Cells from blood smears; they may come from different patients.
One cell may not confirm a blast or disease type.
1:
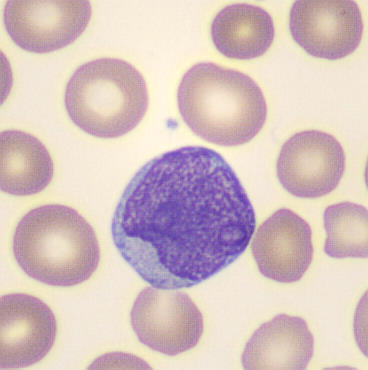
Undifferentiated blast.
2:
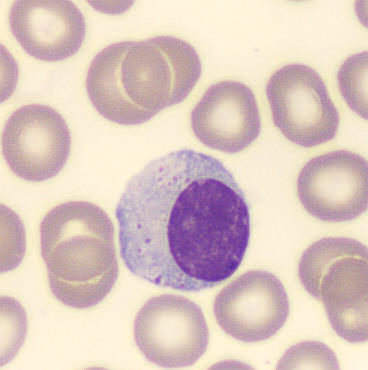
Large granular lymphocyte.
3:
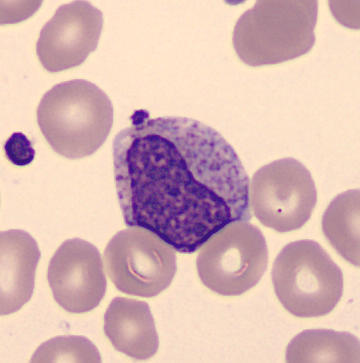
Metamyelocyte.
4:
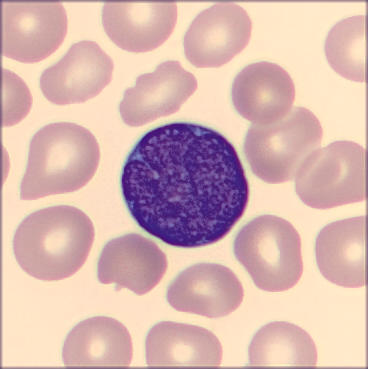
Lymphoblast.
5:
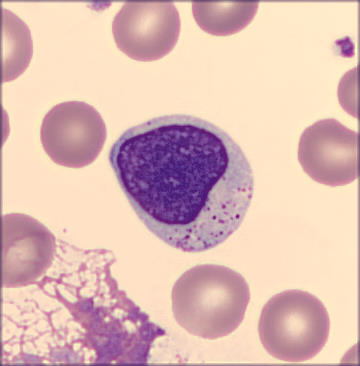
Large granular lymphocyte.
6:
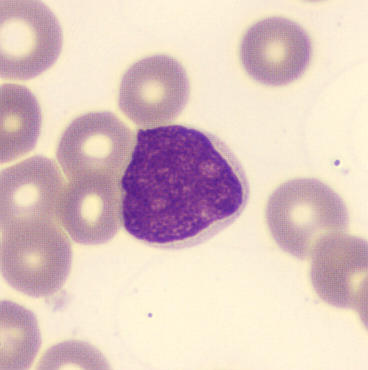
Myeloblast.